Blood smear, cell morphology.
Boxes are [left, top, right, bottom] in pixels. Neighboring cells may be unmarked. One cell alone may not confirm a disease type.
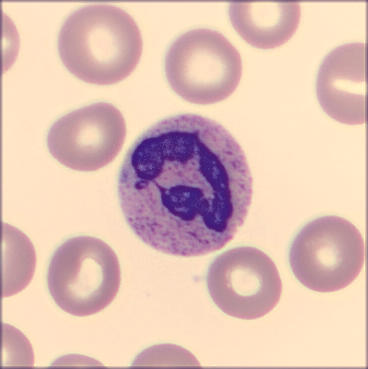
[114, 112, 254, 260]: neutrophil